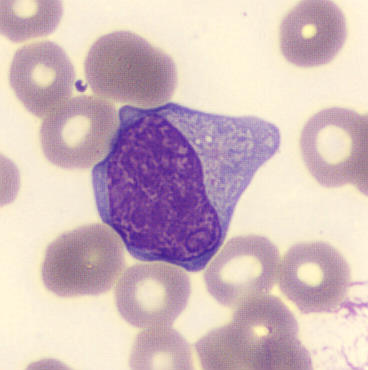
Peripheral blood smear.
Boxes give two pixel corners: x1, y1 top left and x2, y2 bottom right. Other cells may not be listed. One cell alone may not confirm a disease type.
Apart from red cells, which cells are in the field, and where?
Hyperbasophilic/activated lymphocyte: x1=88 y1=98 x2=282 y2=274